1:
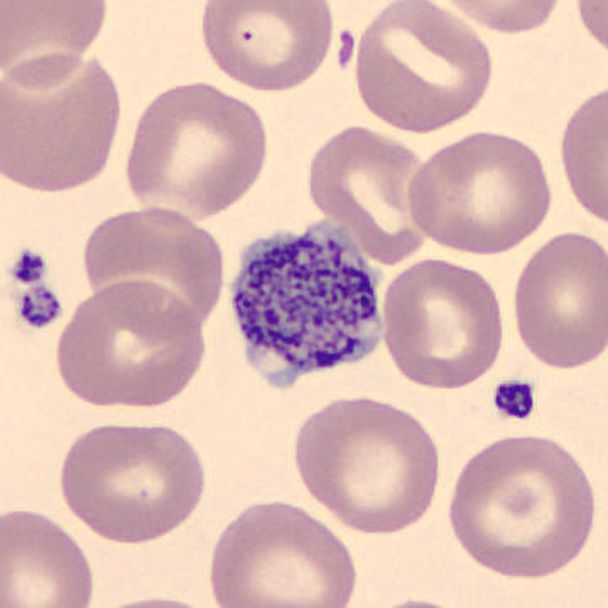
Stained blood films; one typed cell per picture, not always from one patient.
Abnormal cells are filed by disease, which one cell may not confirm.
Giant platelet.
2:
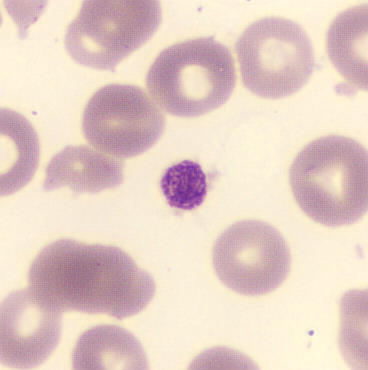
Giant platelet.